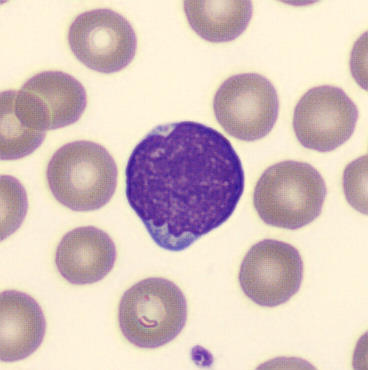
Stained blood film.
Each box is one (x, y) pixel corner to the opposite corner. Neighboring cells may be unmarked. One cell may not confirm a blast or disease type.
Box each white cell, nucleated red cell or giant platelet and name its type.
Lymphoblast: (121, 118) to (247, 253)